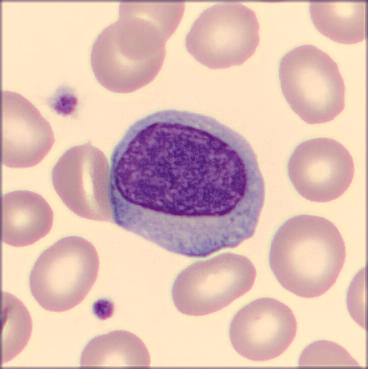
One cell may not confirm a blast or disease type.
Peripheral blood smear.
This is a hyperbasophilic/activated lymphocyte.